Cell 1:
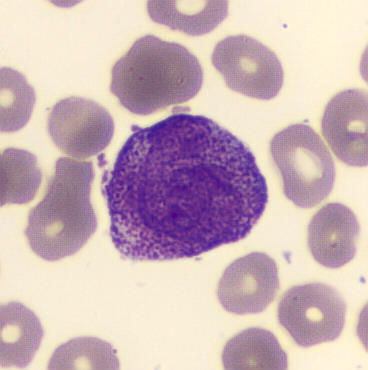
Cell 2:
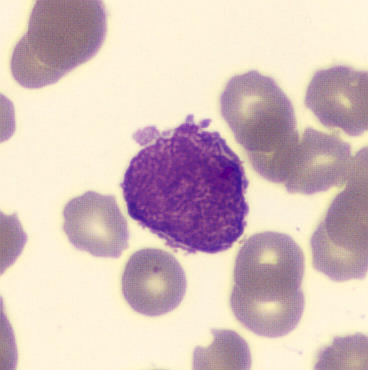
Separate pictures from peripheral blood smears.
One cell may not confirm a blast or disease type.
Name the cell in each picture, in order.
Cell 1: acute promyelocytic leukemia (AML-M3) cell
Cell 2: acute promyelocytic leukemia (AML-M3) cell